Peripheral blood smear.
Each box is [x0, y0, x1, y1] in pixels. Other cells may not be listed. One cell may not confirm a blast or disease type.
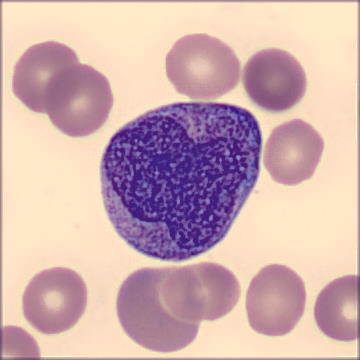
Acute promyelocytic leukemia (AML-M3) cell: [98, 100, 262, 262]